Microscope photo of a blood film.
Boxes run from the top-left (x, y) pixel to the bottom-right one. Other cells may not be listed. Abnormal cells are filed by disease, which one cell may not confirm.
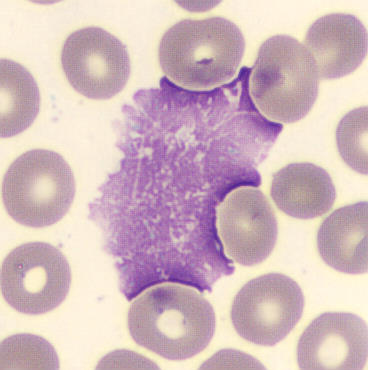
(91, 66) to (279, 300): lysed cell